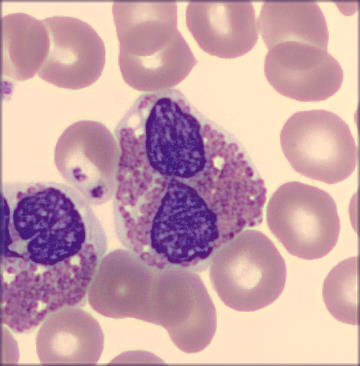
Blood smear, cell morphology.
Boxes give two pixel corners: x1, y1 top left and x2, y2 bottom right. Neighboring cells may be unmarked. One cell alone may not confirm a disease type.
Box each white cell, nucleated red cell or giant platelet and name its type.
Eosinophil: x1=0 y1=178 x2=105 y2=334
Eosinophil: x1=109 y1=85 x2=266 y2=271